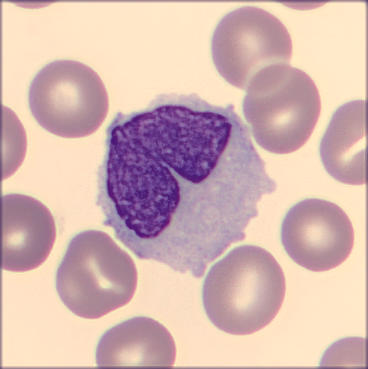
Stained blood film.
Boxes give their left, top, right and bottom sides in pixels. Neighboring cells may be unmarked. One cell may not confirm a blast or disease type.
left=97, top=88, right=270, bottom=279: monocyte